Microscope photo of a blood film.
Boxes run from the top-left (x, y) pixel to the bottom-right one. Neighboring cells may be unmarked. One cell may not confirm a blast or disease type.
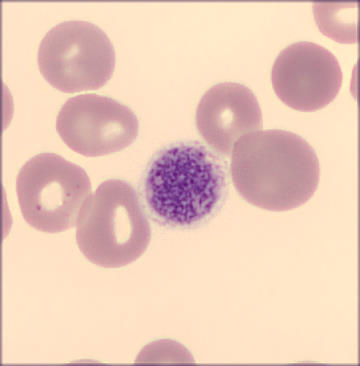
Giant platelet: (140, 142) to (227, 228)